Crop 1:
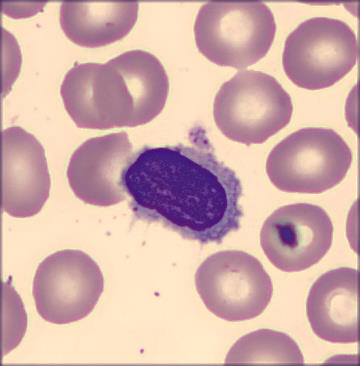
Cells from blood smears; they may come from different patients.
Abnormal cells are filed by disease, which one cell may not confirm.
Large granular lymphocyte.
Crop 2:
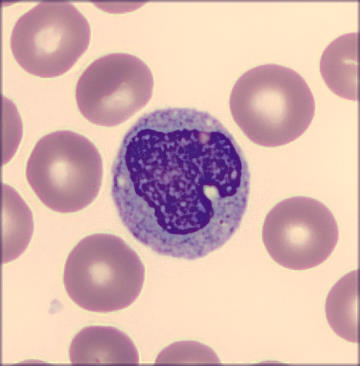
Monocyte.
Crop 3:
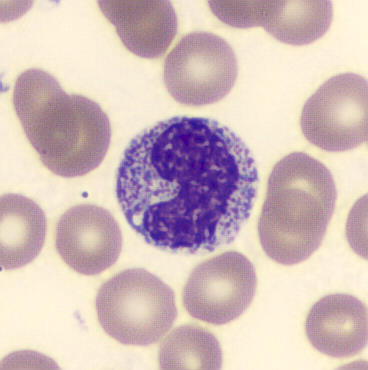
Metamyelocyte.
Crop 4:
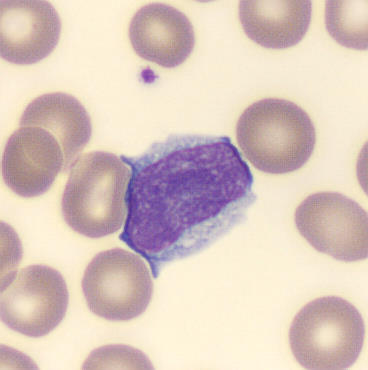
Hyperbasophilic/activated lymphocyte.